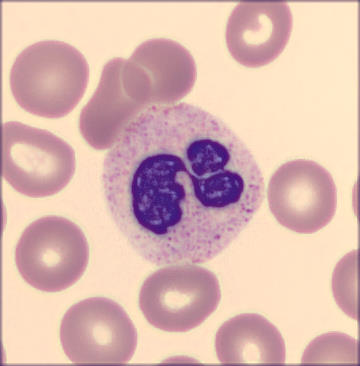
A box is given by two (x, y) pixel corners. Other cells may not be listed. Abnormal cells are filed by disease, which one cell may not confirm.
Stained blood film.
(100, 103)-(263, 267): neutrophil